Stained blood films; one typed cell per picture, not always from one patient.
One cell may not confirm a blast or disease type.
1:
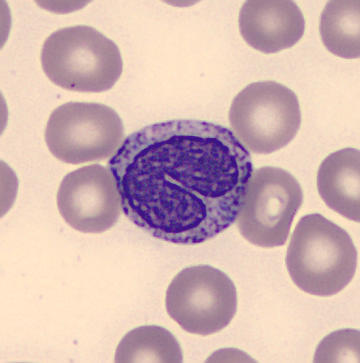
Metamyelocyte.
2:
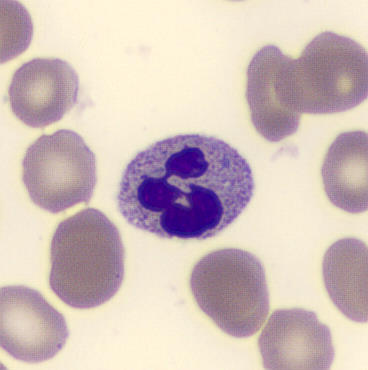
Neutrophil.
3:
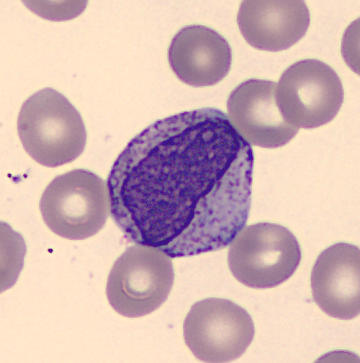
Metamyelocyte.
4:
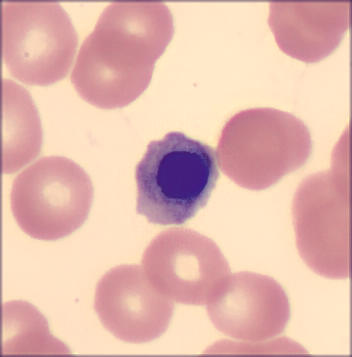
Erythroblast.
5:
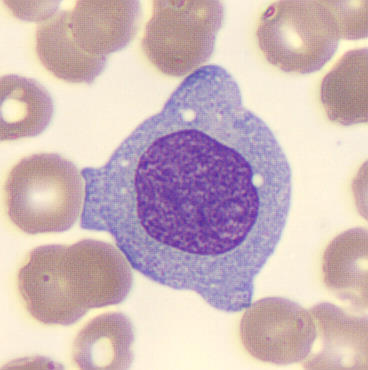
Monoblast.
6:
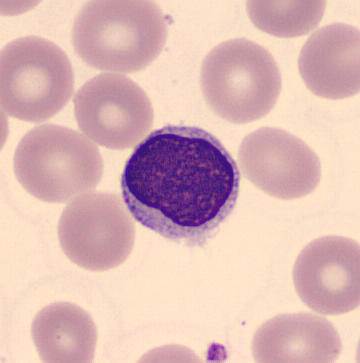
Chronic lymphocytic leukemia cell.